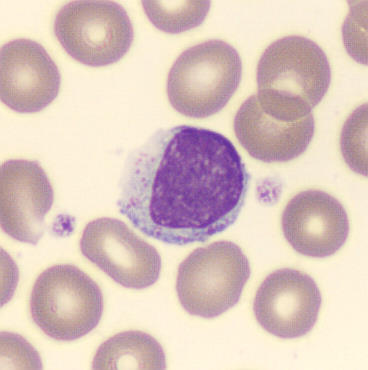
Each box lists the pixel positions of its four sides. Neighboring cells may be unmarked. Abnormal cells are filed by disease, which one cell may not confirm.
Peripheral blood smear.
Large granular lymphocyte: left=118, top=121, right=248, bottom=249